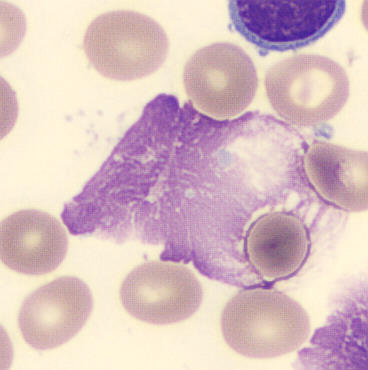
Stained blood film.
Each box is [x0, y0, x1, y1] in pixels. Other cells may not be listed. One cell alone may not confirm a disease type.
[65, 91, 347, 294]: lysed cell